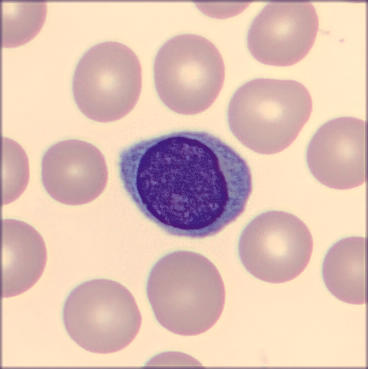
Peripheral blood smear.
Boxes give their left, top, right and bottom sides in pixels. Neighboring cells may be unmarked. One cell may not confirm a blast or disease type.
Lymphocyte: left=118, top=125, right=254, bottom=240